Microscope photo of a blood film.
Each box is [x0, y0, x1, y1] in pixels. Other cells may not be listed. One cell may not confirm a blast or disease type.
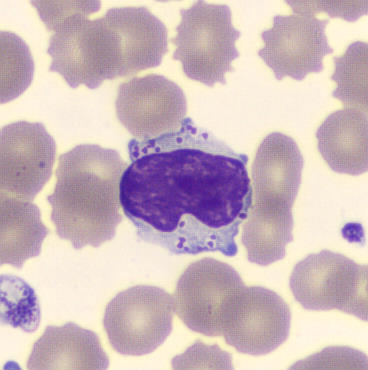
Large granular lymphocyte: [118, 119, 254, 259]